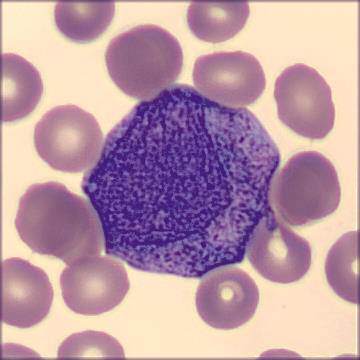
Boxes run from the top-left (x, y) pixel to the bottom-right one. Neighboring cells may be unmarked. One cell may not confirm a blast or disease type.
Stained blood film.
Acute promyelocytic leukemia (AML-M3) cell: (84, 83) to (279, 281)